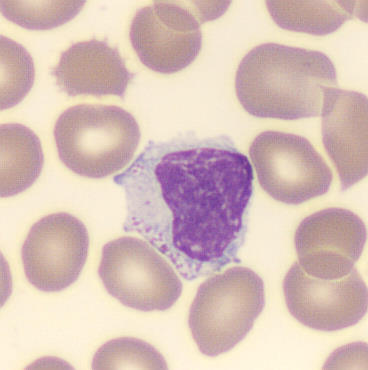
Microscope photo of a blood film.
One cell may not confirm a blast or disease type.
The cell is a large granular lymphocyte.